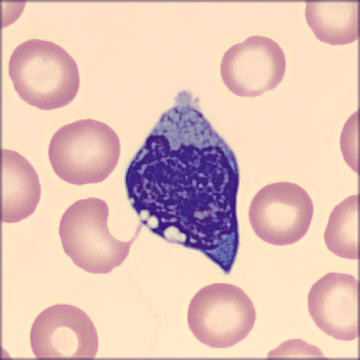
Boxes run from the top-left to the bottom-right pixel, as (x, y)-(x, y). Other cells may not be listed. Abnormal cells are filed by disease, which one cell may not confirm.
Blood smear, cell morphology.
(123, 93)-(244, 272): monocyte